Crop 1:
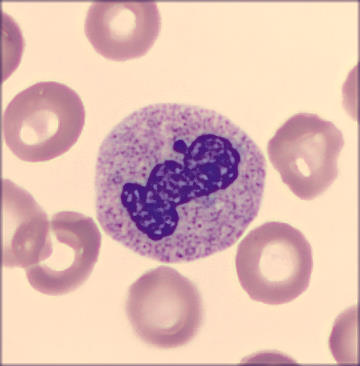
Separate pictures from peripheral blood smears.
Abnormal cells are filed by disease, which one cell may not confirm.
Neutrophil.
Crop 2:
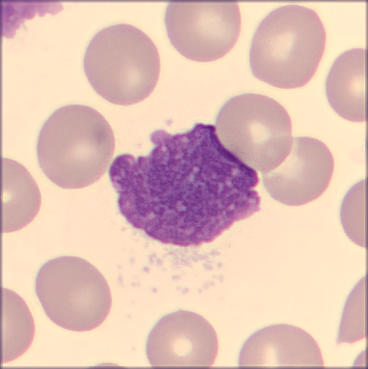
Lysed cell.
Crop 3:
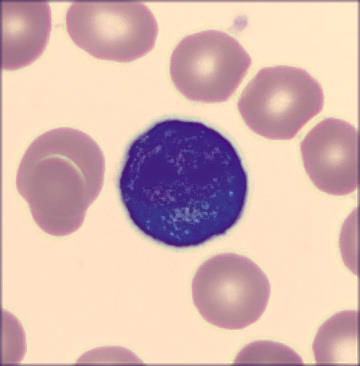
Hyperbasophilic/activated lymphocyte.
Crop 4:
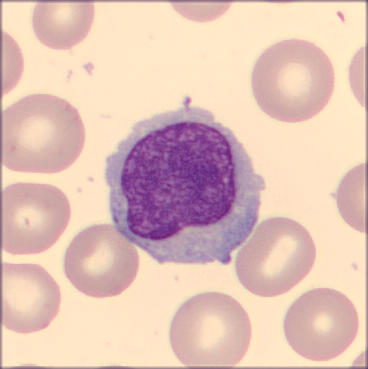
Hyperbasophilic/activated lymphocyte.
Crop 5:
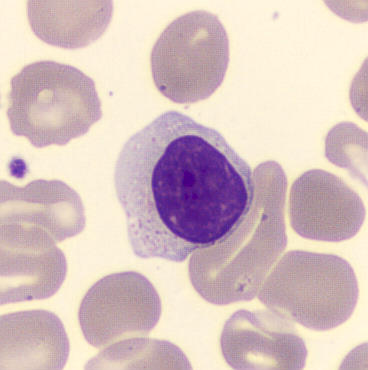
Large granular lymphocyte.
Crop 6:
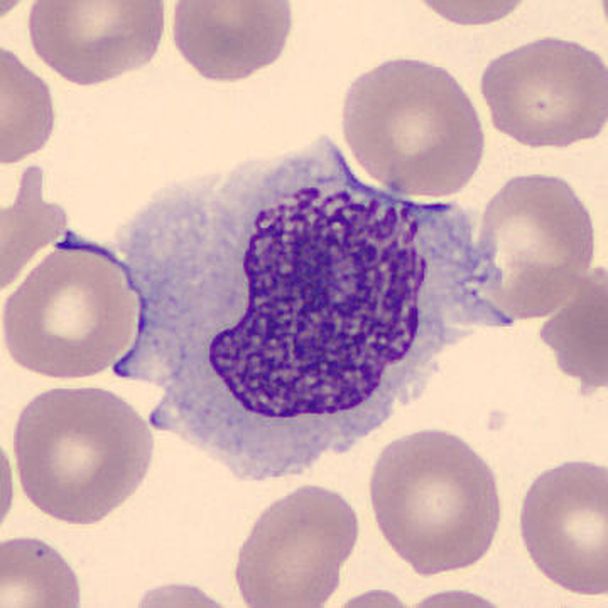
Monocyte.